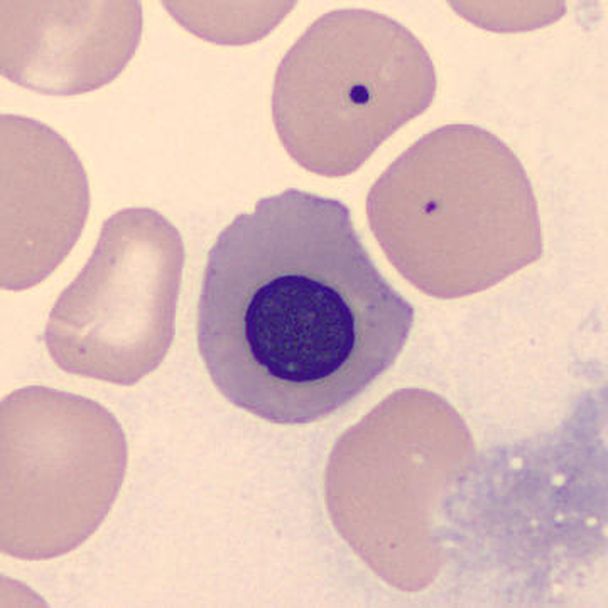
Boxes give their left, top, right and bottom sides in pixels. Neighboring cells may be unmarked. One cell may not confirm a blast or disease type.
Microscope photo of a blood film.
left=193, top=190, right=415, bottom=429: erythroblast